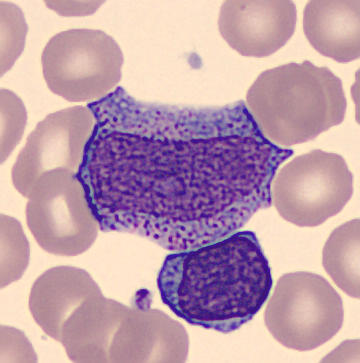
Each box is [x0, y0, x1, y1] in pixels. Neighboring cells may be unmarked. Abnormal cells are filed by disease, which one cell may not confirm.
Peripheral blood smear.
Promyelocyte: [72, 87, 284, 253]
Lymphocyte: [149, 233, 267, 311]